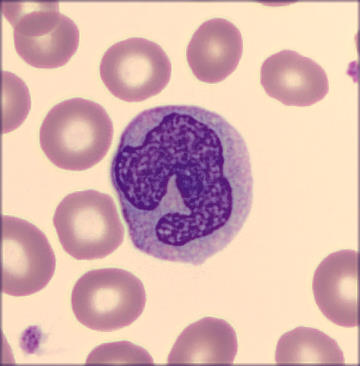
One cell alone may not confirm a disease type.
Stained blood film.
Cell type: monocyte.